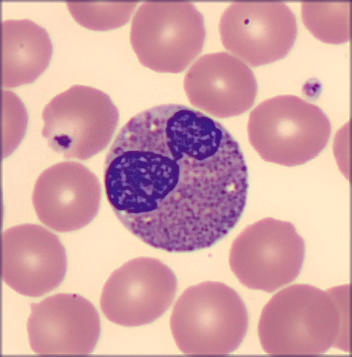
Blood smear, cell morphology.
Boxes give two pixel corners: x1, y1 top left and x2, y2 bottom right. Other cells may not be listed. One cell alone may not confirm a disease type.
x1=103 y1=101 x2=250 y2=252: eosinophil